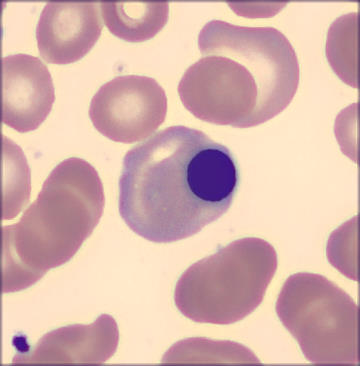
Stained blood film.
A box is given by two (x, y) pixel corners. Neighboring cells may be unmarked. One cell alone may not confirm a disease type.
(116, 125)-(240, 243): erythroblast